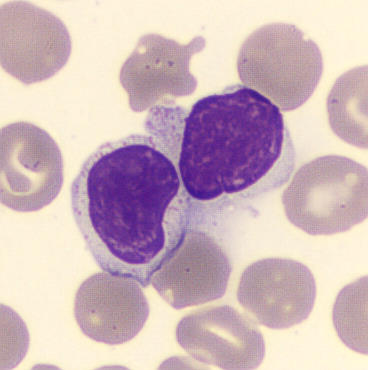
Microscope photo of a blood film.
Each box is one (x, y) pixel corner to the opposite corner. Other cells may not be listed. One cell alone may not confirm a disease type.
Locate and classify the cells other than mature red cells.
Lymphocyte: (70, 133) to (180, 288)
Lymphocyte: (169, 76) to (284, 205)